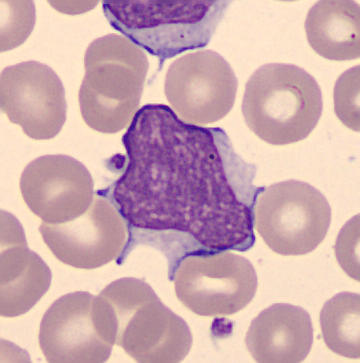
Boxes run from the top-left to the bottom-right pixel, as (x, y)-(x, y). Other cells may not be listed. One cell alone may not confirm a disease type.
Peripheral blood smear.
Mantle cell lymphoma cell: (109, 102)-(258, 277)